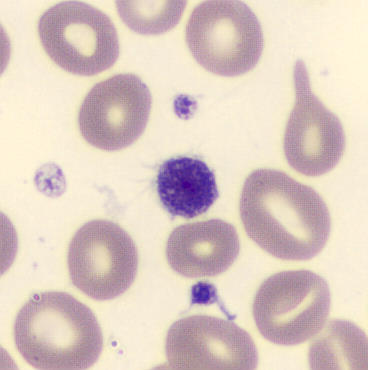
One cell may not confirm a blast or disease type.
Microscope photo of a blood film.
Cell type: giant platelet.